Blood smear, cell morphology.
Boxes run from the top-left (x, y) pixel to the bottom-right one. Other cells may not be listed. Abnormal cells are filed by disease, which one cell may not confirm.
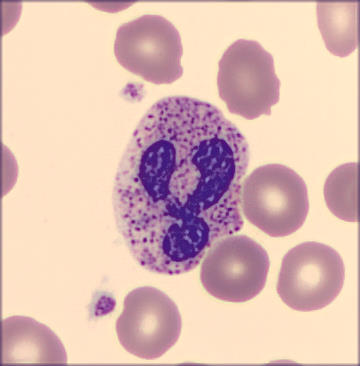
Neutrophil: (109, 96) to (250, 275)